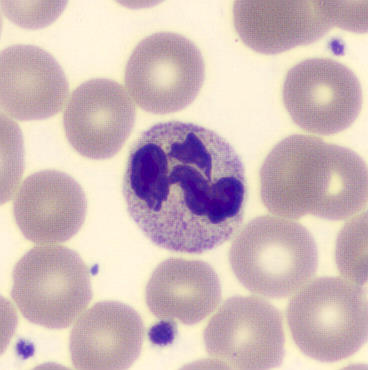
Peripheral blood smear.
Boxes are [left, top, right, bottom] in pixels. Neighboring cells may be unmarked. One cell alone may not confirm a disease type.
Neutrophil: [121, 118, 249, 254]